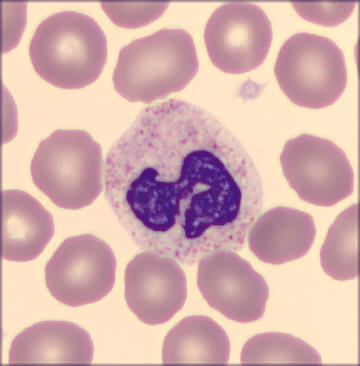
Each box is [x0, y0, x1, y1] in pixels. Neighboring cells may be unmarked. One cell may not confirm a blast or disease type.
Stained blood film.
[101, 100, 263, 267]: neutrophil